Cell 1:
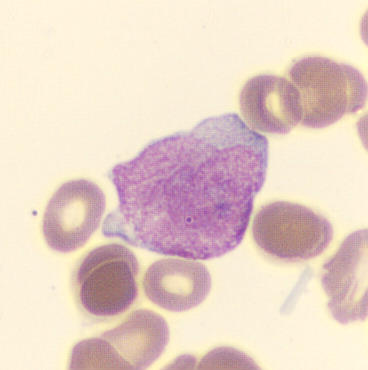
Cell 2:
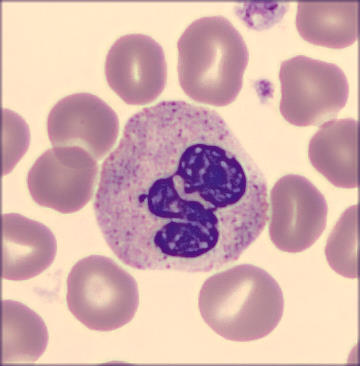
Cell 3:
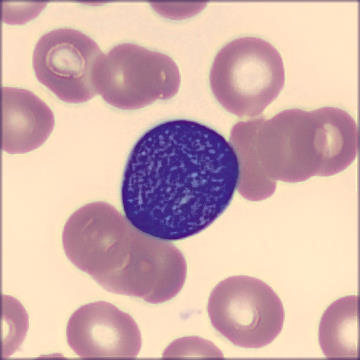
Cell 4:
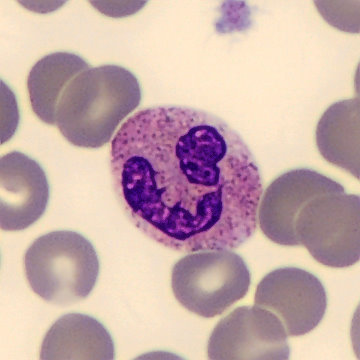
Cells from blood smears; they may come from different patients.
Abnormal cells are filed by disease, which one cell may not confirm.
Cell 1: acute promyelocytic leukemia (AML-M3) cell
Cell 2: neutrophil
Cell 3: undifferentiated blast
Cell 4: neutrophil